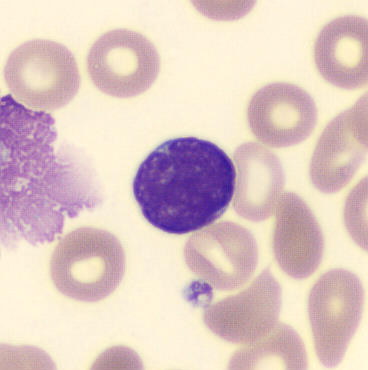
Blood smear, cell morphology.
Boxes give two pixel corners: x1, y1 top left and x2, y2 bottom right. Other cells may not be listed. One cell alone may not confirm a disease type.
x1=2 y1=87 x2=89 y2=254: lysed cell
x1=129 y1=132 x2=238 y2=236: mantle cell lymphoma cell